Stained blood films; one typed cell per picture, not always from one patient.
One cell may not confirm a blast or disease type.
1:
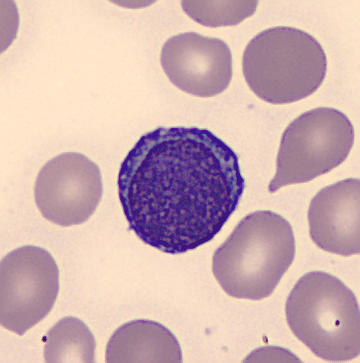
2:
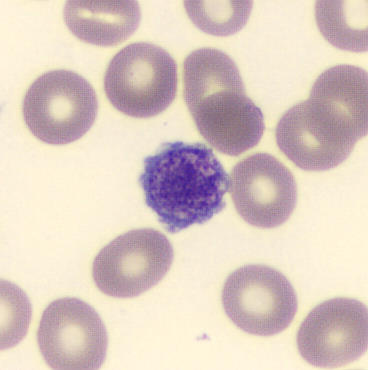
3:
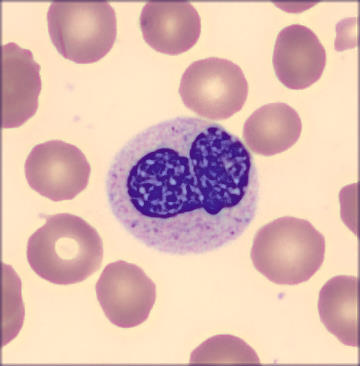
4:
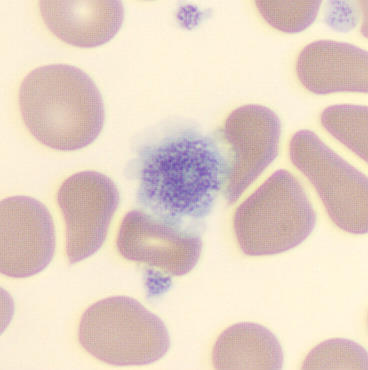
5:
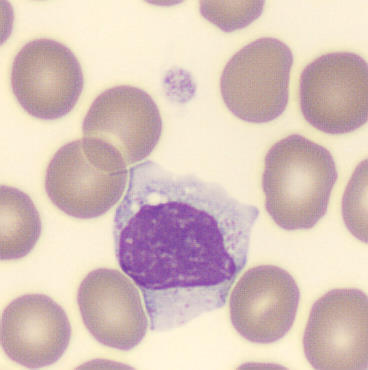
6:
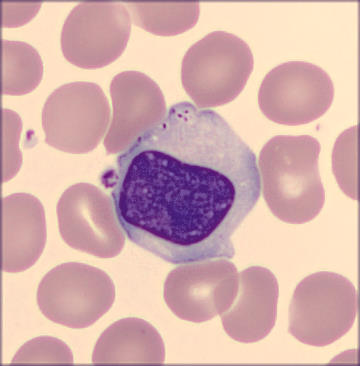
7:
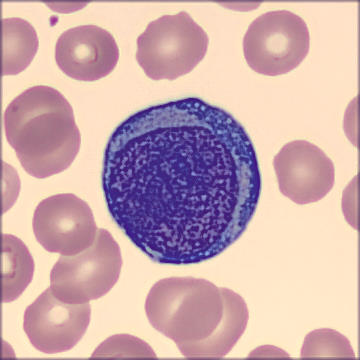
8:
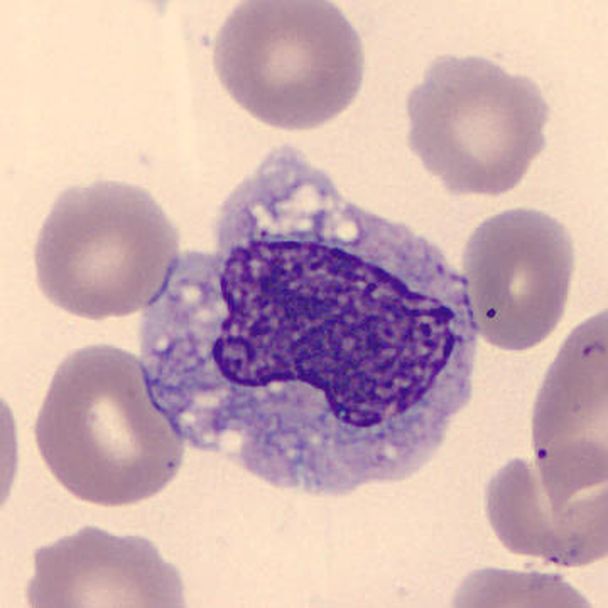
1: myeloblast
2: giant platelet
3: neutrophil
4: giant platelet
5: large granular lymphocyte
6: large granular lymphocyte
7: lymphoblast
8: monocyte